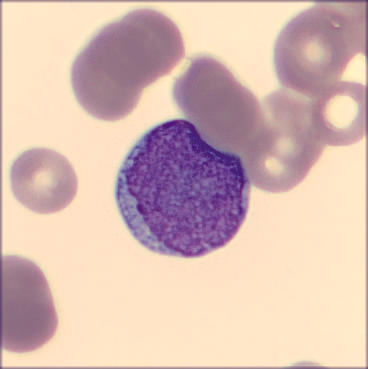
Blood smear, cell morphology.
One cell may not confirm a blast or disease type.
Myeloblast.